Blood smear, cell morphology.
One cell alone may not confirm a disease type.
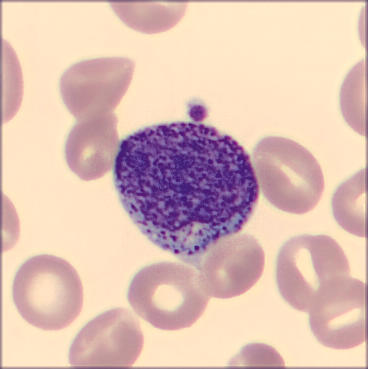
The cell is a myelocyte.